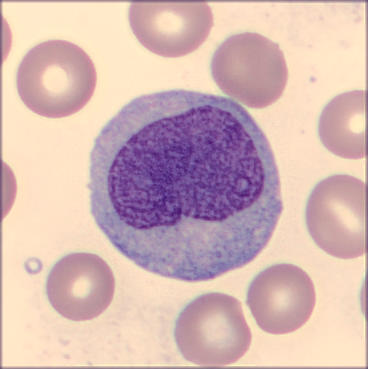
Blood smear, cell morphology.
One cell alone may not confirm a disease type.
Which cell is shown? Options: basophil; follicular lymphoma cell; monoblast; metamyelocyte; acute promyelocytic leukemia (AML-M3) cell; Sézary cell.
The cell is a monoblast.